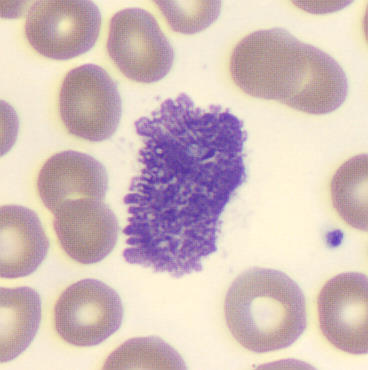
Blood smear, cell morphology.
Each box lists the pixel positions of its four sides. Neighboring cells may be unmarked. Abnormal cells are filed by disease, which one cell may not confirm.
Lysed cell: left=118, top=90, right=251, bottom=282